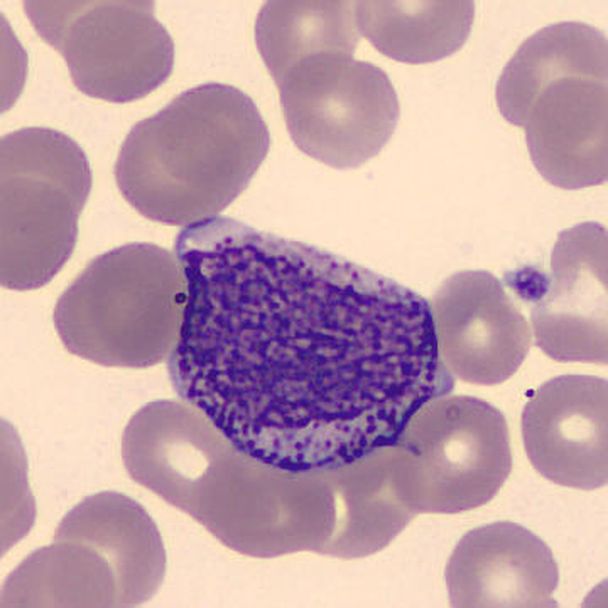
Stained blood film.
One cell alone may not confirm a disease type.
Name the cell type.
Promyelocyte.